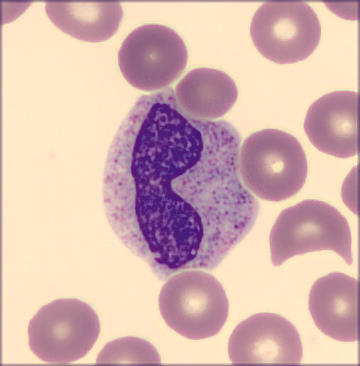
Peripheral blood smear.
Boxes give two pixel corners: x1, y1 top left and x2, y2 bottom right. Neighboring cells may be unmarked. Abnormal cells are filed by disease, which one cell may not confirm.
Metamyelocyte: x1=98 y1=85 x2=254 y2=283